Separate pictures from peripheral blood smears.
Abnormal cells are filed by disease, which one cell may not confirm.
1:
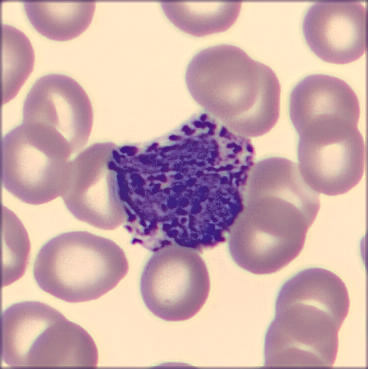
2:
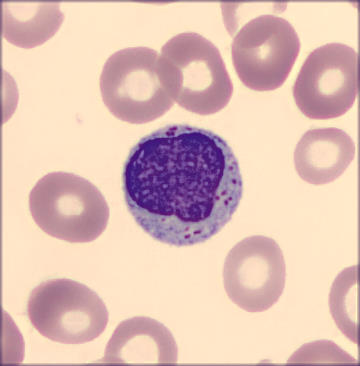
1: basophil
2: large granular lymphocyte